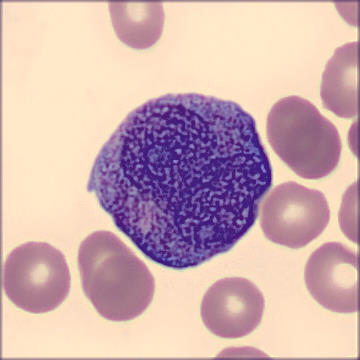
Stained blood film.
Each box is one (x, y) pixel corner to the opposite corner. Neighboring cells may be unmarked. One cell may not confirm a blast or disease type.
Acute promyelocytic leukemia (AML-M3) cell: (86, 89) to (270, 271)